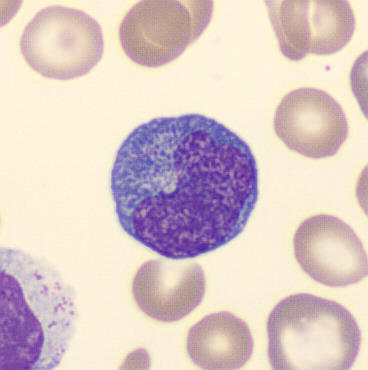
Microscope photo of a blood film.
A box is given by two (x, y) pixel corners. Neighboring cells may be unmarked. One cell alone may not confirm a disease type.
Hyperbasophilic/activated lymphocyte: (107, 107)-(263, 259)